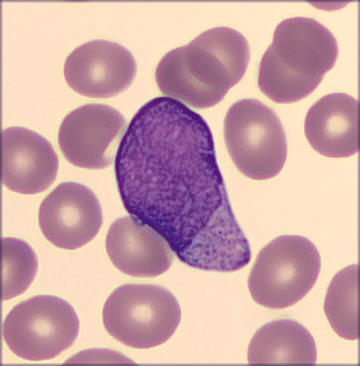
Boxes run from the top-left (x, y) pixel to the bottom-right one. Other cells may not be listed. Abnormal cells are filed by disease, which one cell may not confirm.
Microscope photo of a blood film.
Myeloblast: (111, 98) to (249, 272)